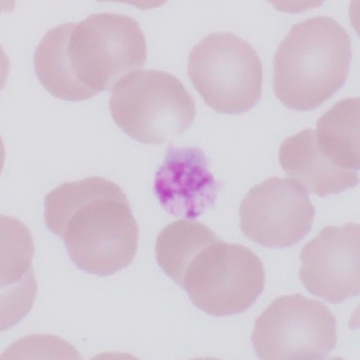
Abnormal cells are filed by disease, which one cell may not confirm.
Peripheral blood smear.
The cell is a giant platelet.